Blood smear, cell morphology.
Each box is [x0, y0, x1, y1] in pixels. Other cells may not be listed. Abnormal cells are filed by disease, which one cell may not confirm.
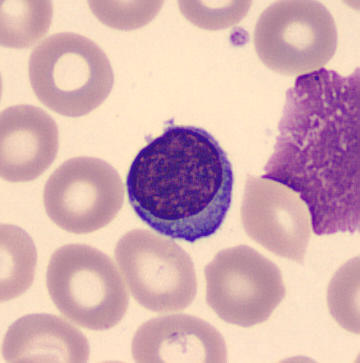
Chronic lymphocytic leukemia cell: [125, 123, 235, 243]
Lysed cell: [241, 61, 360, 236]